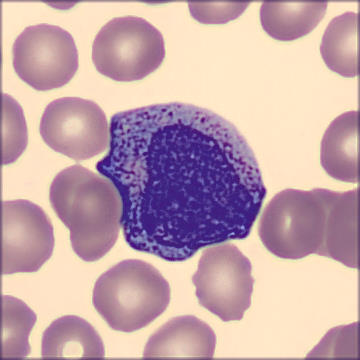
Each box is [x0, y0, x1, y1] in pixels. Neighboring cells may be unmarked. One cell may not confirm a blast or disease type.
Blood smear, cell morphology.
Acute promyelocytic leukemia (AML-M3) cell: [96, 100, 268, 262]